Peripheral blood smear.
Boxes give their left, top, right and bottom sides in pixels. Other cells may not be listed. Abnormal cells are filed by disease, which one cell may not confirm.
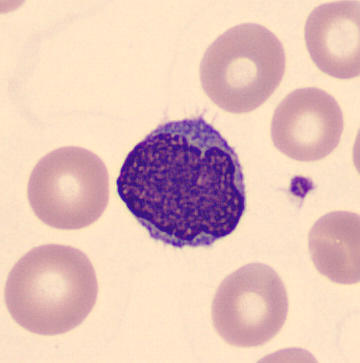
Marginal zone lymphoma cell: left=115, top=115, right=249, bottom=251